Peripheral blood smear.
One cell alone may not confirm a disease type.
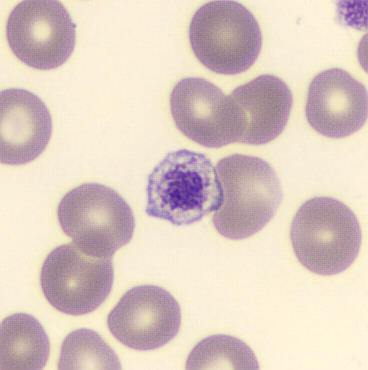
Giant platelet.